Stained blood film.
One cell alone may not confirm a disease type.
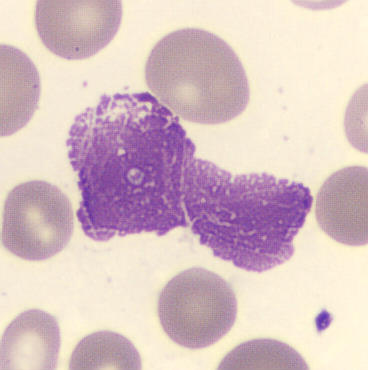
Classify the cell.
The cell is a lysed cell.